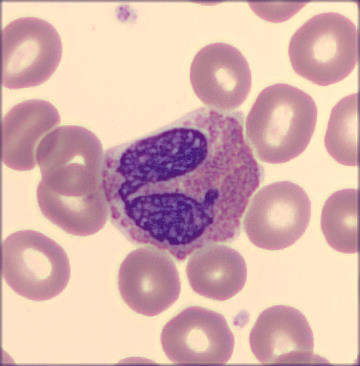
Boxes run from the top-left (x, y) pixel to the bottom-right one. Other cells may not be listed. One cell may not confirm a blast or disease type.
Stained blood film.
Eosinophil: (100, 107) to (261, 262)